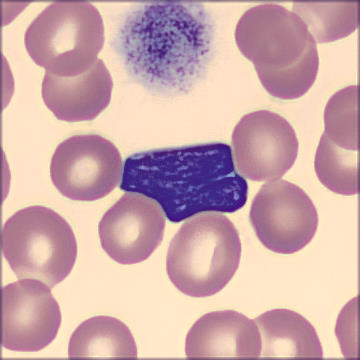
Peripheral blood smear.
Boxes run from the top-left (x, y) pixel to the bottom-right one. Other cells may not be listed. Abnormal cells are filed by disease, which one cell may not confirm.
Chronic lymphocytic leukemia cell: (119, 138) to (248, 223)